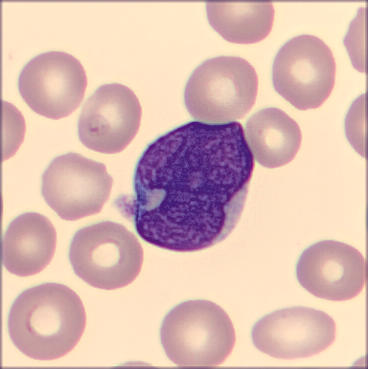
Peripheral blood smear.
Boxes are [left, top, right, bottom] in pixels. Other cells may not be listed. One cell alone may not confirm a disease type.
Lymphoblast: [130, 117, 256, 253]